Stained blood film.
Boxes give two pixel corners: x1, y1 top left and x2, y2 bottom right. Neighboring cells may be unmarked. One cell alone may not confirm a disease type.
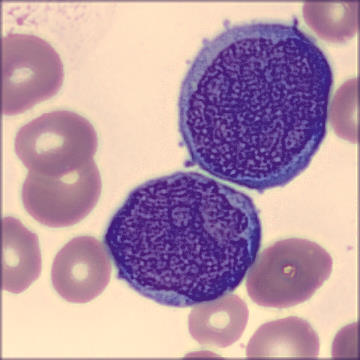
Undifferentiated blast: x1=101 y1=169 x2=263 y2=308
Undifferentiated blast: x1=175 y1=18 x2=335 y2=193